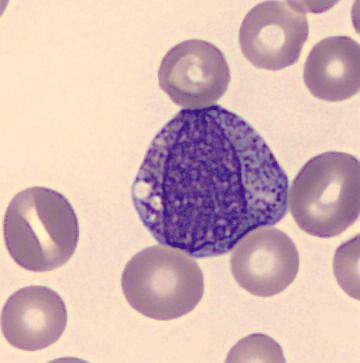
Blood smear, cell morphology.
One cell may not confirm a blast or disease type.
The cell is a myelocyte.